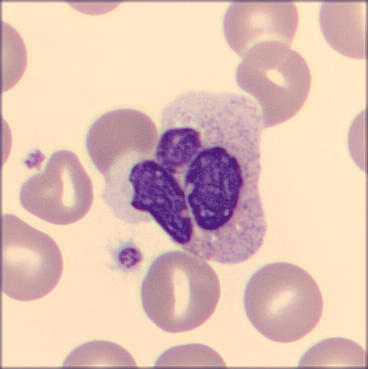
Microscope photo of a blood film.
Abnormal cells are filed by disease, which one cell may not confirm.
This is a neutrophil.